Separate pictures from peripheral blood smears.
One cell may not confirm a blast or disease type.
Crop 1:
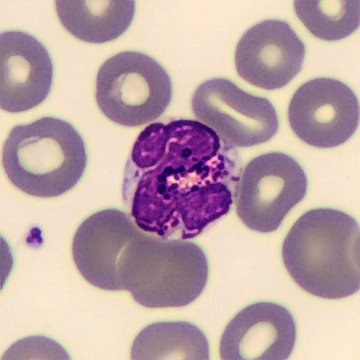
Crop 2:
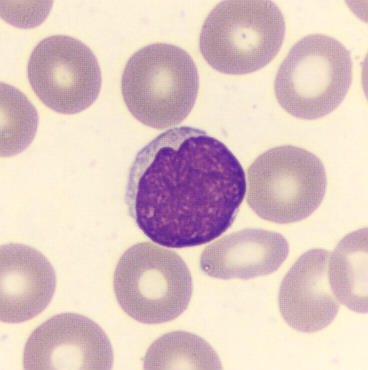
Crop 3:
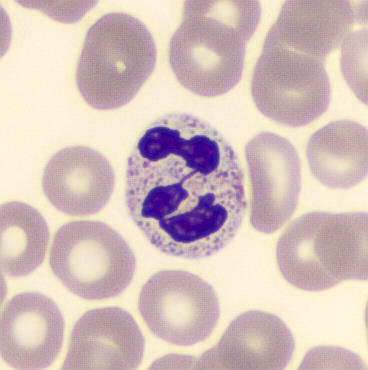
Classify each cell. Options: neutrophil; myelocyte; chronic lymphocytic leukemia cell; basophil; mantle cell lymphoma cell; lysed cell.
Crop 1: basophil
Crop 2: mantle cell lymphoma cell
Crop 3: neutrophil